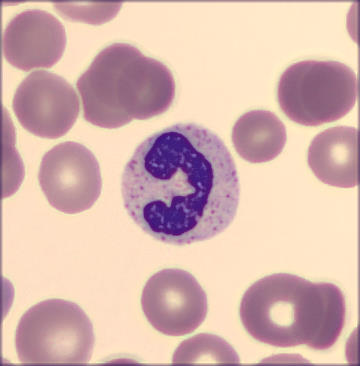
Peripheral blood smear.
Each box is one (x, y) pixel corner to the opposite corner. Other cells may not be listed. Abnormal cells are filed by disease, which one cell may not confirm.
(120, 121) to (240, 247): neutrophil